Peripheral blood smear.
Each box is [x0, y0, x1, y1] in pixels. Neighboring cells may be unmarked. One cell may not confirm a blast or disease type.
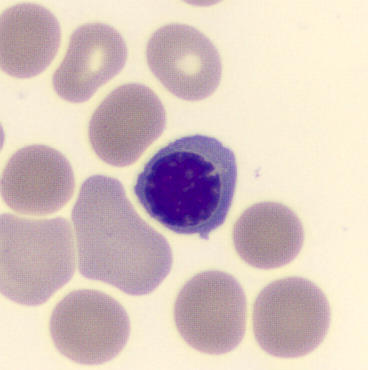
[135, 131, 240, 238]: erythroblast